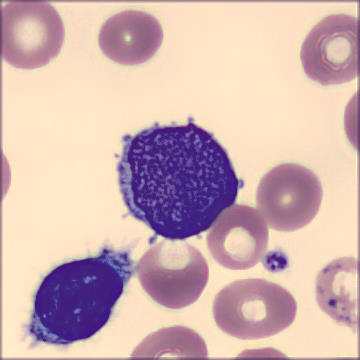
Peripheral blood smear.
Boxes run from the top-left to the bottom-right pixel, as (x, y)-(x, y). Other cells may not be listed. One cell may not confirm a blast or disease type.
(18, 244)-(129, 332): lymphocyte
(115, 118)-(240, 241): undifferentiated blast